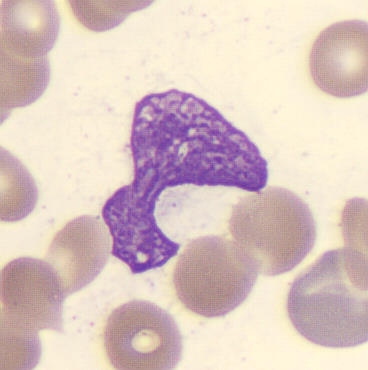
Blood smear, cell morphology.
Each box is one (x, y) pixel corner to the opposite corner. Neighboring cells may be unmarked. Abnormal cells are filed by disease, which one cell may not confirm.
(102, 83) to (268, 276): lysed cell